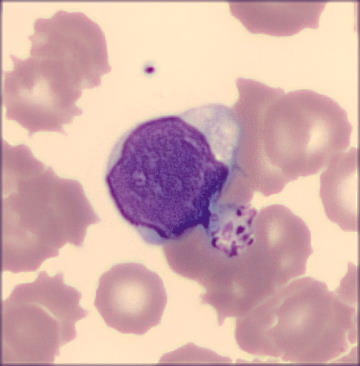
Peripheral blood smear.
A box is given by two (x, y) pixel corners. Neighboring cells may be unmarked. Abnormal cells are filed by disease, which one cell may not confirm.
Large granular lymphocyte: (103, 111)-(243, 262)